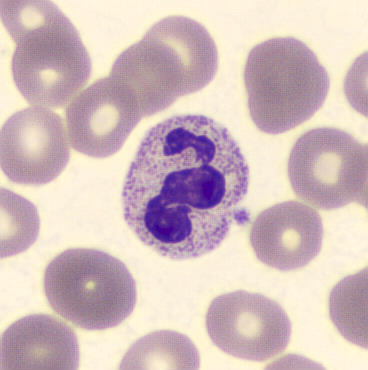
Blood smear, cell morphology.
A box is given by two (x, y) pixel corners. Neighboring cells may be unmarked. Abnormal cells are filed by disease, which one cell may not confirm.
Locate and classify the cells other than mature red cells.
Neutrophil: (120, 112)-(252, 262)